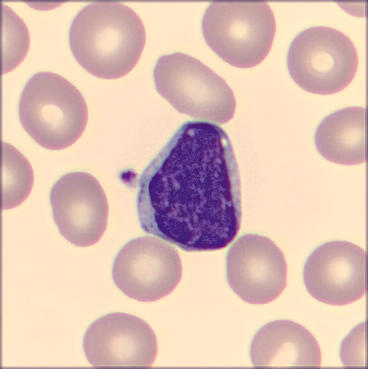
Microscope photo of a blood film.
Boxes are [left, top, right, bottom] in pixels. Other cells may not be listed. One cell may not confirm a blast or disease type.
[134, 118, 242, 253]: chronic lymphocytic leukemia cell